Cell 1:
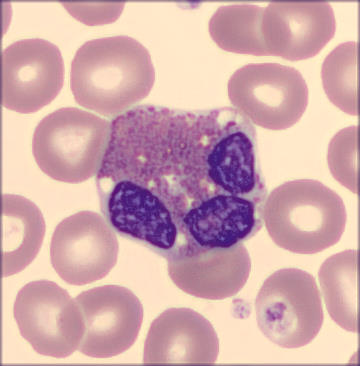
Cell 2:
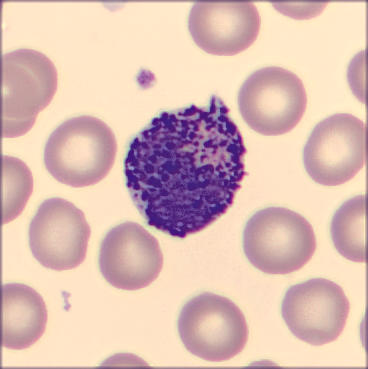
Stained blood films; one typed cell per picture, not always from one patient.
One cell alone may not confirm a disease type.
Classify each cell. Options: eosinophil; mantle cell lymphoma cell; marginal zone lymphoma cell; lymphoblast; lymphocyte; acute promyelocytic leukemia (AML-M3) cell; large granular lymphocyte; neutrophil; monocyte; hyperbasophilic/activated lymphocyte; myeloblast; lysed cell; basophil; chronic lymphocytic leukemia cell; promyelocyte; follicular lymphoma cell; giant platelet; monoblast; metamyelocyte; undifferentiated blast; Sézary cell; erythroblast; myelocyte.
Cell 1: eosinophil
Cell 2: basophil